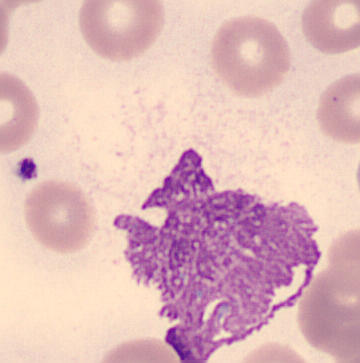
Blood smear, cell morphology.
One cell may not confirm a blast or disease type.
The cell is a lysed cell.